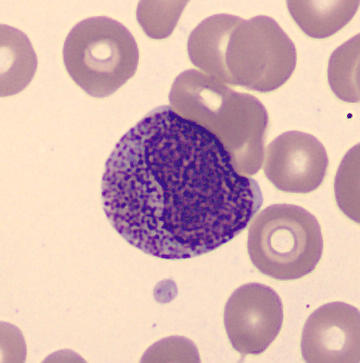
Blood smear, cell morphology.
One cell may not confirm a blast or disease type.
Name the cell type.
Myelocyte.